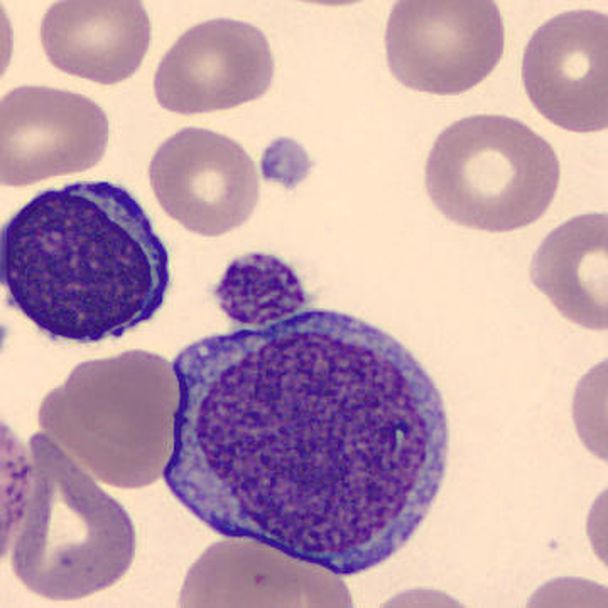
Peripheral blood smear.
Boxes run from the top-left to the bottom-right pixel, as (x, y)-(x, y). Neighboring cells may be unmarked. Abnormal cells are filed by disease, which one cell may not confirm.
(5, 164)-(161, 336): lymphocyte
(166, 297)-(449, 575): myeloblast